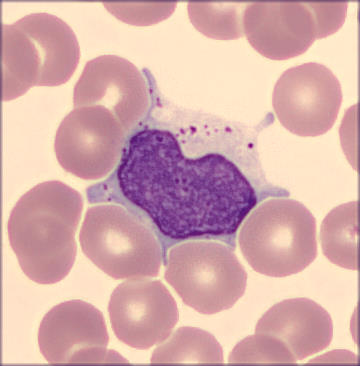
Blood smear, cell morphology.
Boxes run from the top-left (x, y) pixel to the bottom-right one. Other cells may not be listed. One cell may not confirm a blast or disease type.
Large granular lymphocyte: (114, 99) to (268, 255)